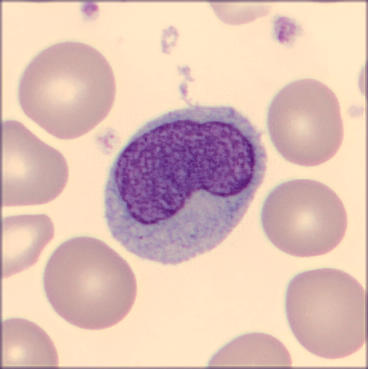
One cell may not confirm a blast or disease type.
Peripheral blood smear.
Monocyte.